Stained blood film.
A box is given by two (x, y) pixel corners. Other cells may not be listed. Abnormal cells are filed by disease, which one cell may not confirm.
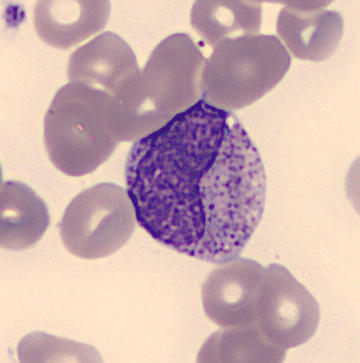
(120, 99)-(268, 265): metamyelocyte